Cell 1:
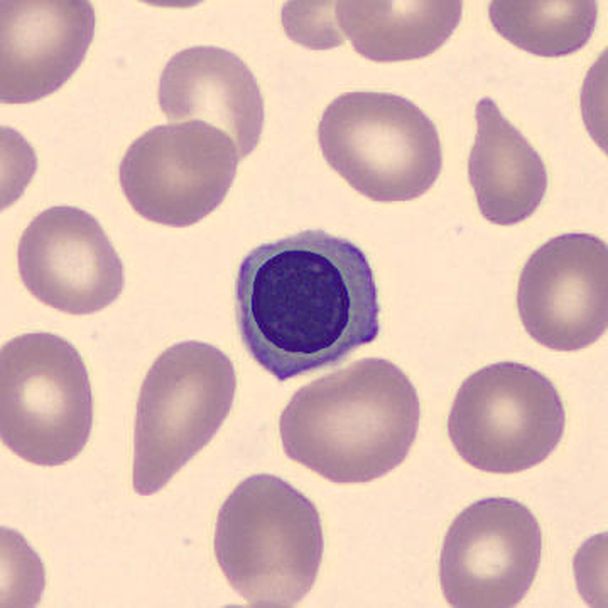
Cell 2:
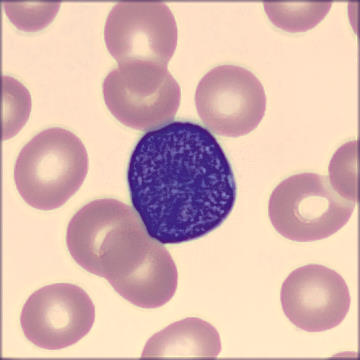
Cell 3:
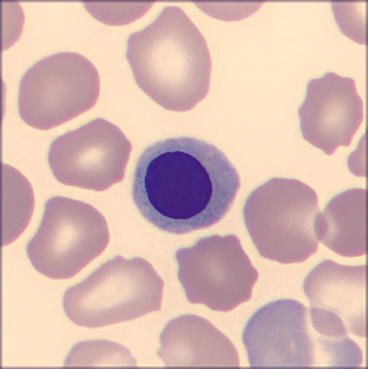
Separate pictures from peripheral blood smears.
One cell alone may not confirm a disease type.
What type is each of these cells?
Cell 1: erythroblast
Cell 2: undifferentiated blast
Cell 3: erythroblast